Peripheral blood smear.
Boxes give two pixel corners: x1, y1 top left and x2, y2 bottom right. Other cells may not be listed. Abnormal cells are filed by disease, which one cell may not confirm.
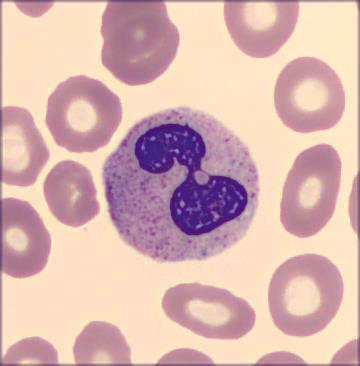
x1=100 y1=105 x2=260 y2=264: neutrophil